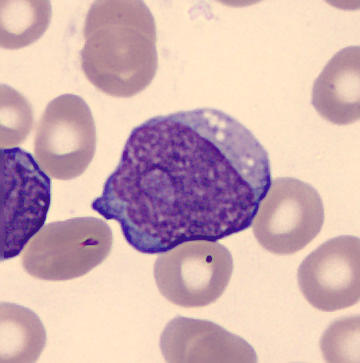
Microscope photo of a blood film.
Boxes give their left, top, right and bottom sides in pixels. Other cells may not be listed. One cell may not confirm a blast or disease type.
left=95, top=105, right=272, bottom=254: lymphoblast